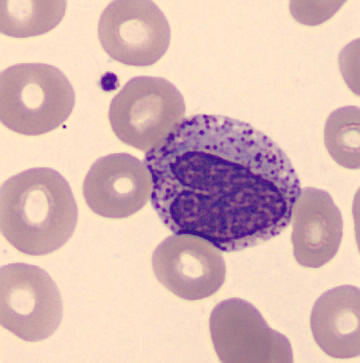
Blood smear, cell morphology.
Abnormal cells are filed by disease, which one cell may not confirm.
This is a metamyelocyte.